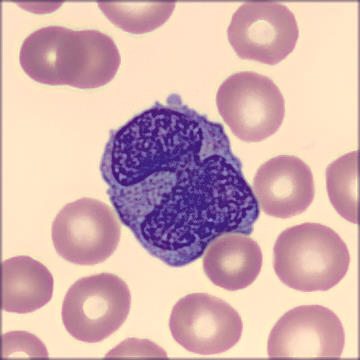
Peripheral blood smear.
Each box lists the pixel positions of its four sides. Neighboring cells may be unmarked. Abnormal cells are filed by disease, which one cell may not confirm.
left=98, top=95, right=259, bottom=269: acute promyelocytic leukemia (AML-M3) cell